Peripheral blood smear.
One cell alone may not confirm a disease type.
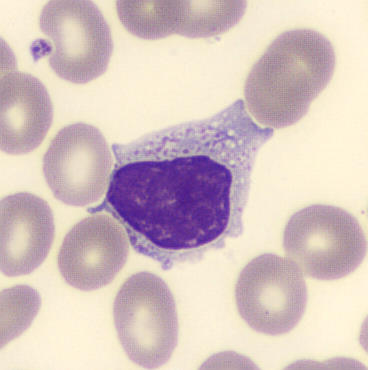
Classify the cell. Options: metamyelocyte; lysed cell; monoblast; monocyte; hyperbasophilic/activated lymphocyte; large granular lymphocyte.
The cell is a large granular lymphocyte.